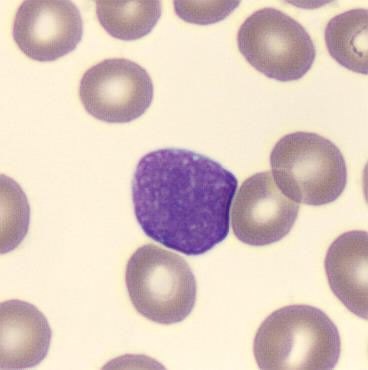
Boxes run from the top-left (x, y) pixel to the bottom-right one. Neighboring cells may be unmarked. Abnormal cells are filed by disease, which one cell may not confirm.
Blood smear, cell morphology.
Undifferentiated blast: (128, 142) to (242, 257)